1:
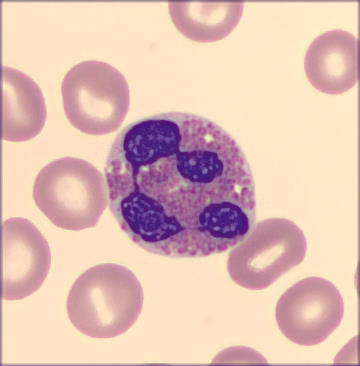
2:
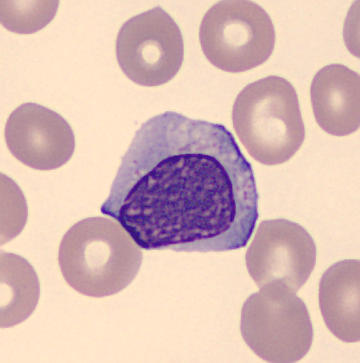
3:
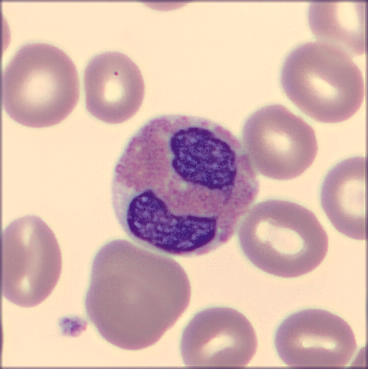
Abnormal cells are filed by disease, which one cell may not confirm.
Cells from blood smears; they may come from different patients.
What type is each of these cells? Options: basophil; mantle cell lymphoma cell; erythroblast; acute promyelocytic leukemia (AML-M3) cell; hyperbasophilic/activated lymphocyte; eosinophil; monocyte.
1: eosinophil
2: hyperbasophilic/activated lymphocyte
3: eosinophil